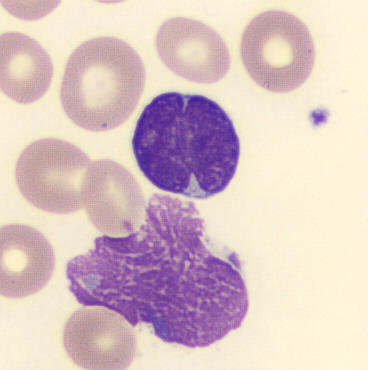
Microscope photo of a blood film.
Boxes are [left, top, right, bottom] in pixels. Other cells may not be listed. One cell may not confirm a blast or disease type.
Lysed cell: [65, 190, 252, 351]
Follicular lymphoma cell: [119, 88, 238, 192]